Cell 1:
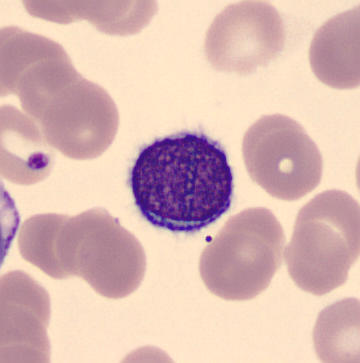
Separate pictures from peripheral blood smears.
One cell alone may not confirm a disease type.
Marginal zone lymphoma cell.
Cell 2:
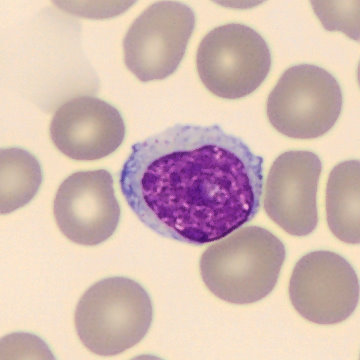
Chronic lymphocytic leukemia cell.
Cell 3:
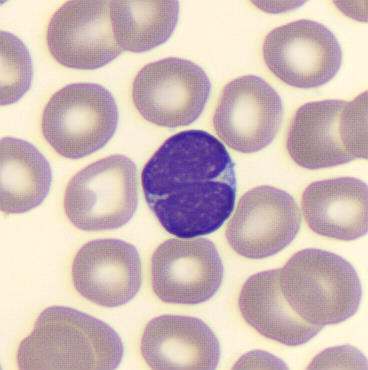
Follicular lymphoma cell.
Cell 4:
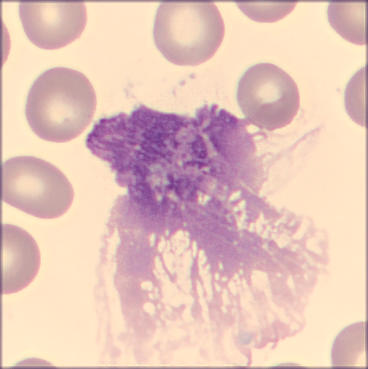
Lysed cell.
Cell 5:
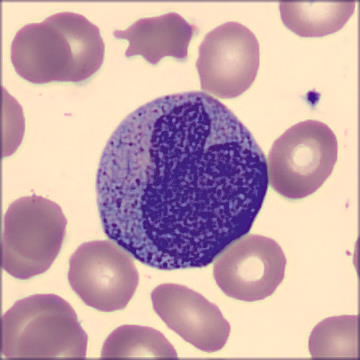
Acute promyelocytic leukemia (AML-M3) cell.
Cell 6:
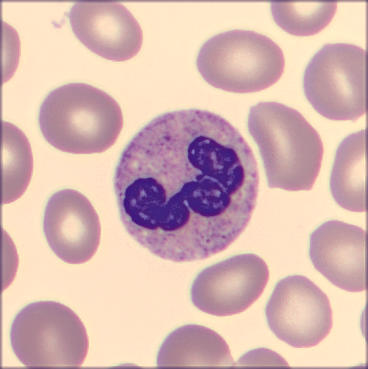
Neutrophil.
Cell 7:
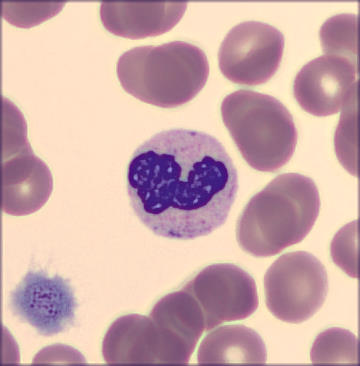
Neutrophil.
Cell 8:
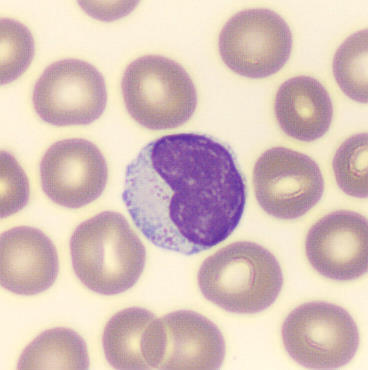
Large granular lymphocyte.